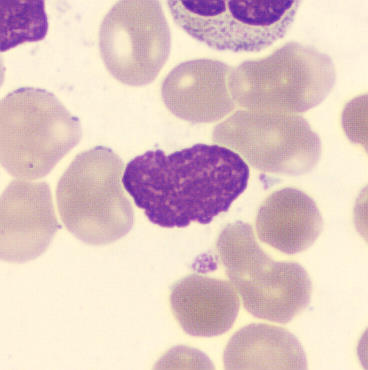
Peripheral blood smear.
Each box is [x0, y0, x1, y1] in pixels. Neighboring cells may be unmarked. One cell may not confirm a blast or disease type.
Lysed cell: [122, 140, 251, 229]